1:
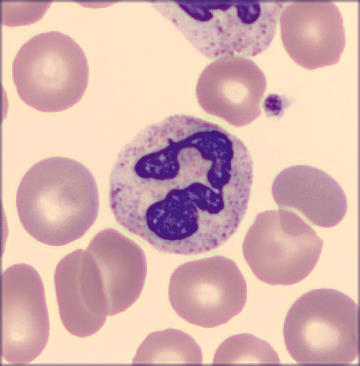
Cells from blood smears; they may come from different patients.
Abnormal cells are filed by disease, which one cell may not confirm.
Neutrophil.
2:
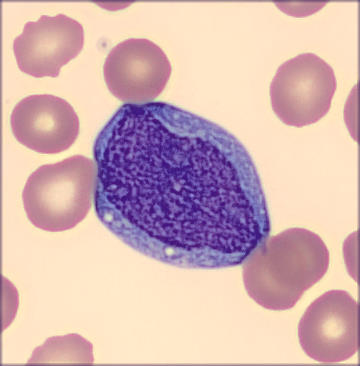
Undifferentiated blast.
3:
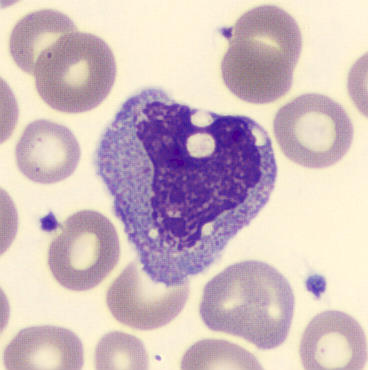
Monocyte.
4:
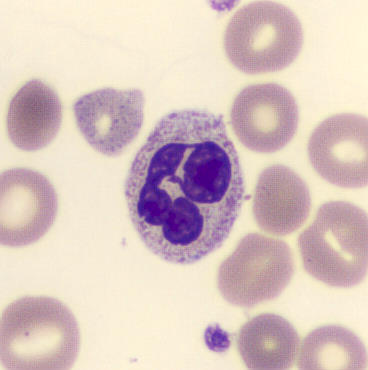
Neutrophil.